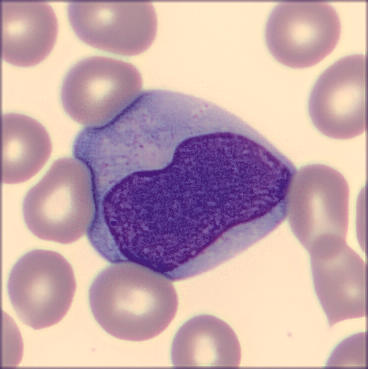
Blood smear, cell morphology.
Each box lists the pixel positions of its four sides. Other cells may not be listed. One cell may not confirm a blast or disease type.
Hyperbasophilic/activated lymphocyte: left=76, top=88, right=293, bottom=284